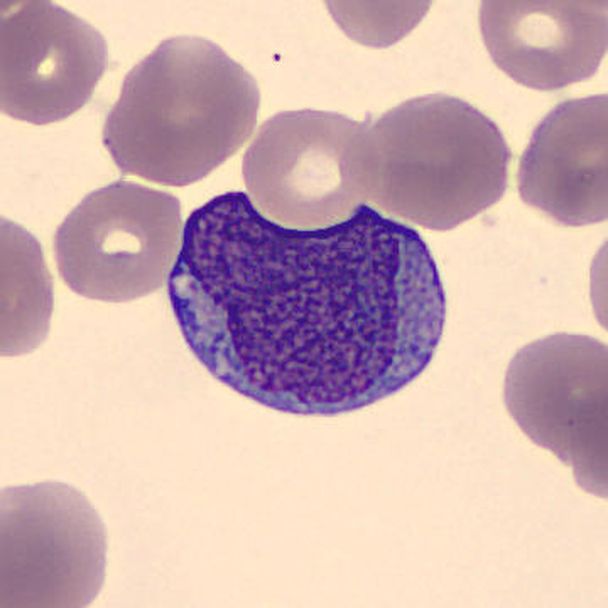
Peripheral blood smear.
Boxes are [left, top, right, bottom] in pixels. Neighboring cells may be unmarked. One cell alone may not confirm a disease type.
[161, 193, 453, 420]: myeloblast